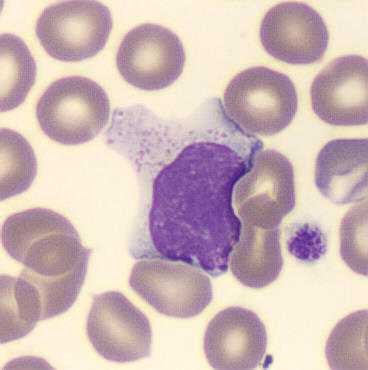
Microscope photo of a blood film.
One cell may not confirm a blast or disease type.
Large granular lymphocyte.